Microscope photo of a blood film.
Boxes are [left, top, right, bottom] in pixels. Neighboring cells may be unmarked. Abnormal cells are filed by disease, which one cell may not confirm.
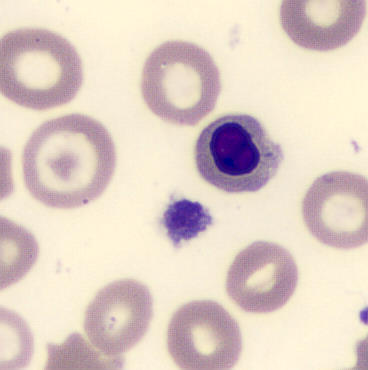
Giant platelet: [192, 111, 283, 193]